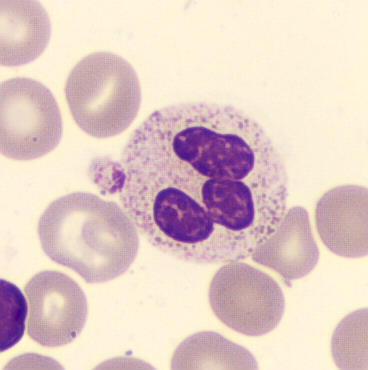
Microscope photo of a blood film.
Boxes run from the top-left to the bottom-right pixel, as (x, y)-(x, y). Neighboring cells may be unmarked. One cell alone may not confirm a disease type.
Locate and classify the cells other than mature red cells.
Neutrophil: (120, 99)-(287, 267)